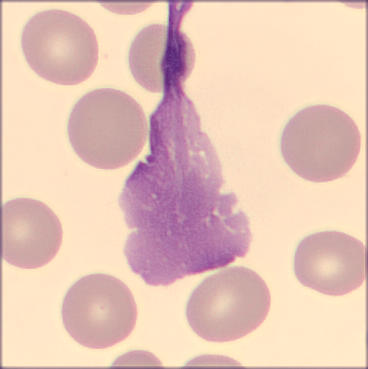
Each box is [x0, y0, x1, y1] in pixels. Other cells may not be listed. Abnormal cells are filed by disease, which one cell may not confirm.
Peripheral blood smear.
Lysed cell: [119, 107, 251, 285]